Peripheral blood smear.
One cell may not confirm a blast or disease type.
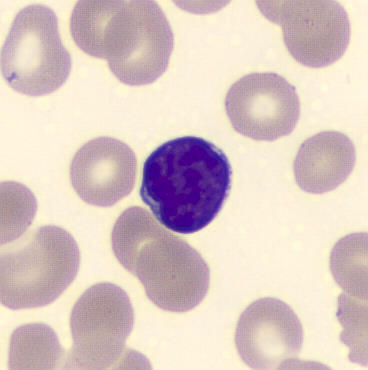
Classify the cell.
Chronic lymphocytic leukemia cell.